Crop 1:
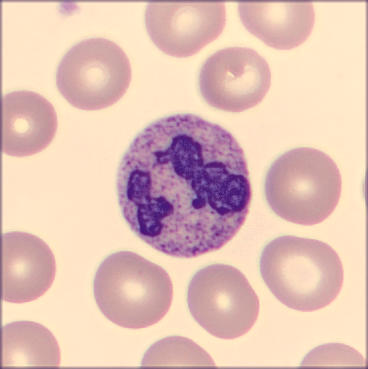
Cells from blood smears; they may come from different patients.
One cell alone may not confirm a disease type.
Neutrophil.
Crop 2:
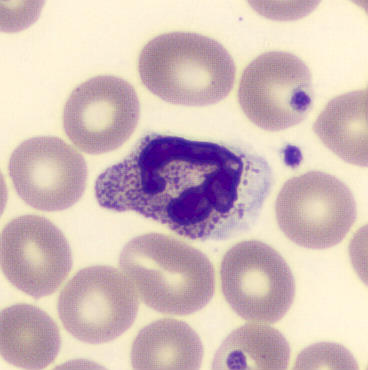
Neutrophil.